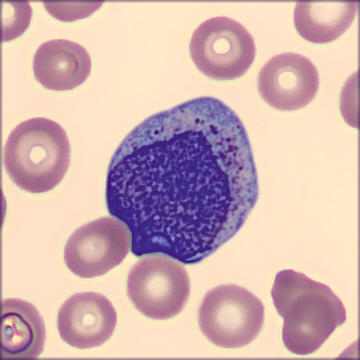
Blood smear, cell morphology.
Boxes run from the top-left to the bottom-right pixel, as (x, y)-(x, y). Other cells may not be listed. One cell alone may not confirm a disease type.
Acute promyelocytic leukemia (AML-M3) cell: (103, 97)-(261, 266)